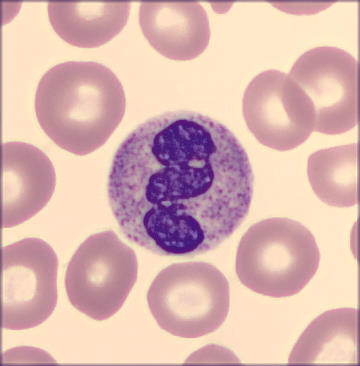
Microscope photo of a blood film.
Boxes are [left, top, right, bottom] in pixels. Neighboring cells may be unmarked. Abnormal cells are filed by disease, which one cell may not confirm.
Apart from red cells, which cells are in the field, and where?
Neutrophil: [105, 106, 253, 256]